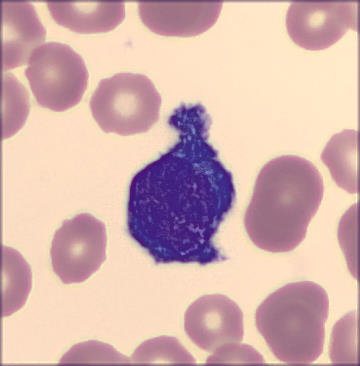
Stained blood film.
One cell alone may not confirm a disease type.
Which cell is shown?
The cell is a hyperbasophilic/activated lymphocyte.